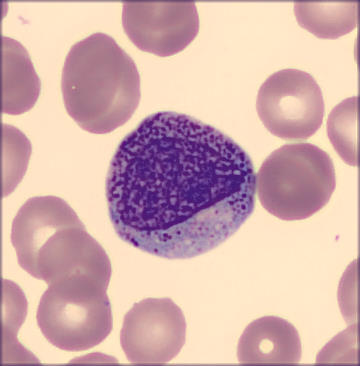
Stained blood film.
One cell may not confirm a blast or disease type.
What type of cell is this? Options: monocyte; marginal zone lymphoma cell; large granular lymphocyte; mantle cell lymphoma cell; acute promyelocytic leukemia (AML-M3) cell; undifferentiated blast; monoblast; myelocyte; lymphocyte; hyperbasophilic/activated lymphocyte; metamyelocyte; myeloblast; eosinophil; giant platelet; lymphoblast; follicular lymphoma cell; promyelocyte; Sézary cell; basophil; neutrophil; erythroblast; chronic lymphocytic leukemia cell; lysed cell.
This is a promyelocyte.